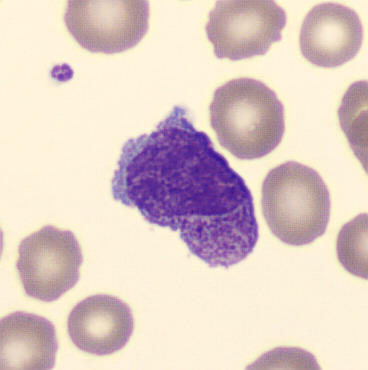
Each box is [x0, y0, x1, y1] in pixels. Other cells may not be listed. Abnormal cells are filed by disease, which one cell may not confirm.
Blood smear, cell morphology.
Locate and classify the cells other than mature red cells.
Myelocyte: [109, 106, 259, 270]